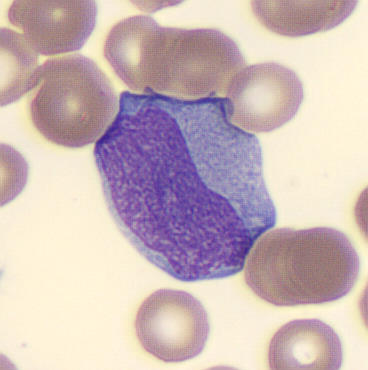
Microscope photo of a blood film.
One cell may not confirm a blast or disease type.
Cell type: myeloblast.